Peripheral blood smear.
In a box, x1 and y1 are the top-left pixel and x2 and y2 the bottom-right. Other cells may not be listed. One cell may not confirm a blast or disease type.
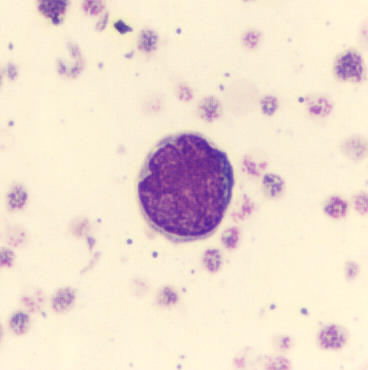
Sézary cell: x1=135 y1=128 x2=237 y2=243